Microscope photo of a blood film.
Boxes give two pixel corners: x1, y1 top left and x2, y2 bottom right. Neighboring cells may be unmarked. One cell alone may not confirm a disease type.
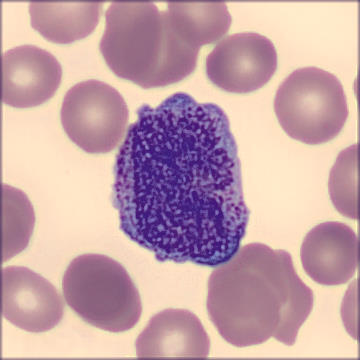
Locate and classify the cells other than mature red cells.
Acute promyelocytic leukemia (AML-M3) cell: x1=111 y1=90 x2=251 y2=268